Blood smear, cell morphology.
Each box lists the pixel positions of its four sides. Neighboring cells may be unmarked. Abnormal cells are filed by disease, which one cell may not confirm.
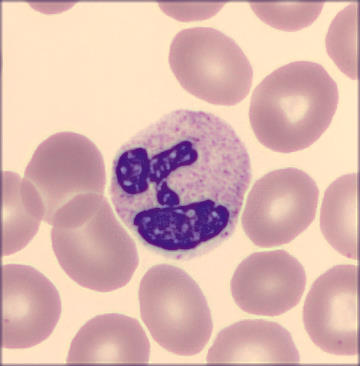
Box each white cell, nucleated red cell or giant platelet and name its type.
Neutrophil: left=109, top=108, right=251, bottom=261